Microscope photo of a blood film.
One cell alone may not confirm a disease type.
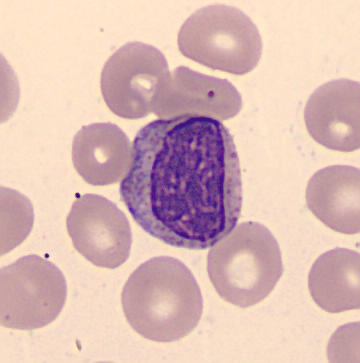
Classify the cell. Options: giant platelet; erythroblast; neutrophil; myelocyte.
Myelocyte.